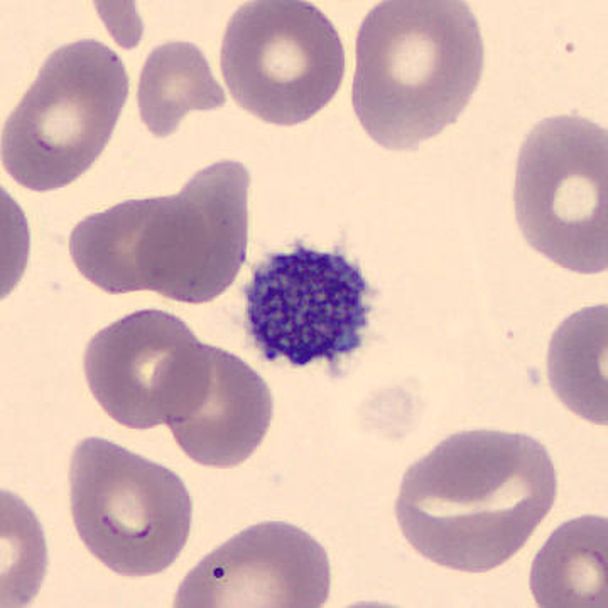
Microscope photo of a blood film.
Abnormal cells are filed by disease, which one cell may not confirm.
Classified as a giant platelet.